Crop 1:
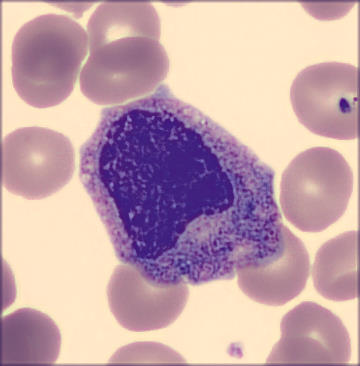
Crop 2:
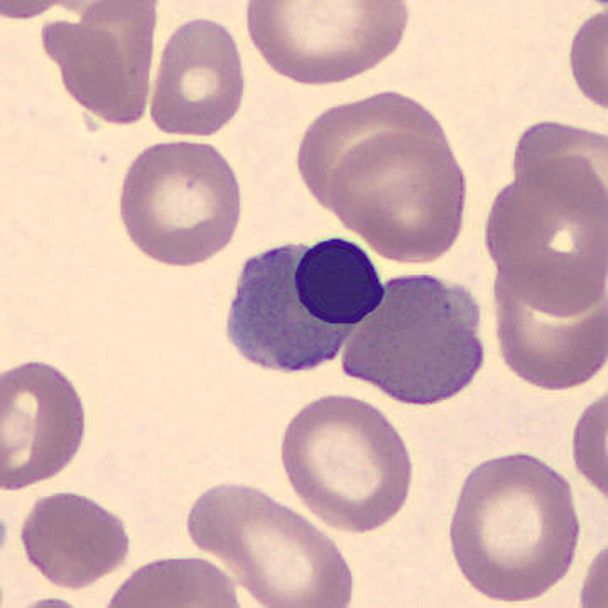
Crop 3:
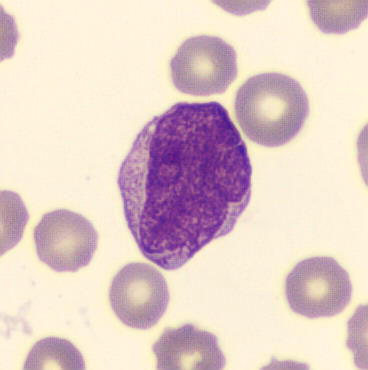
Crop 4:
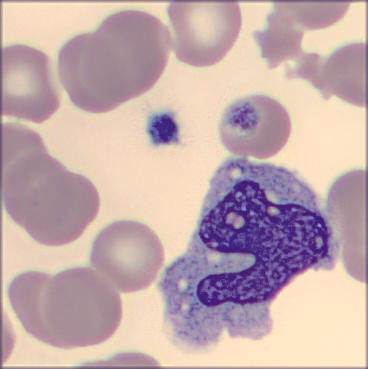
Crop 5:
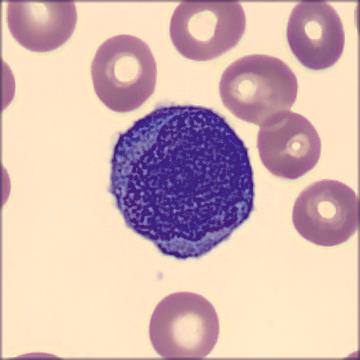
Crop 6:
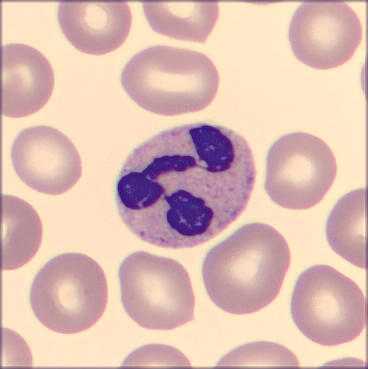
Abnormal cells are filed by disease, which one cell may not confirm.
Stained blood films; one typed cell per picture, not always from one patient.
Crop 1: promyelocyte
Crop 2: erythroblast
Crop 3: acute promyelocytic leukemia (AML-M3) cell
Crop 4: monocyte
Crop 5: acute promyelocytic leukemia (AML-M3) cell
Crop 6: neutrophil